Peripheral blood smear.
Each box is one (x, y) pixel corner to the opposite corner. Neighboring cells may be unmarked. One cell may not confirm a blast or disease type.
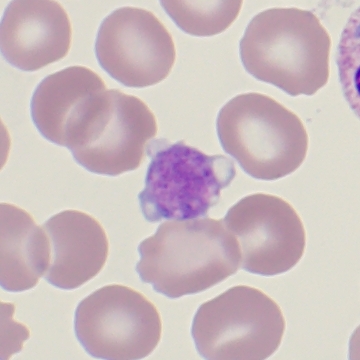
Giant platelet: (138, 139) to (222, 225)